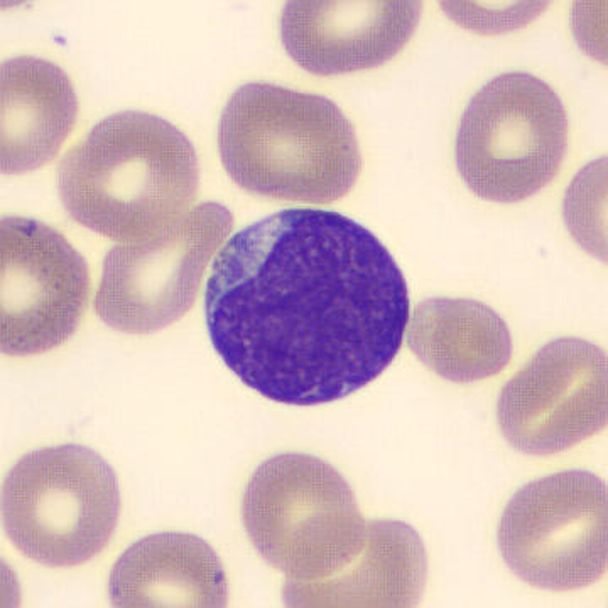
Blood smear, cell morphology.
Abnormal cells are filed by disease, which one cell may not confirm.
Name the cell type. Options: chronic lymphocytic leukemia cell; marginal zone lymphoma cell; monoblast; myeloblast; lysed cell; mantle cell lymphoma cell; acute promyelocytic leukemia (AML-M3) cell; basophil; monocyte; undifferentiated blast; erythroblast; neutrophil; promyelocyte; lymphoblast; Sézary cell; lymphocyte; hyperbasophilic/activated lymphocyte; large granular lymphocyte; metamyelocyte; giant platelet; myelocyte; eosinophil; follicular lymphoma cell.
Myeloblast.